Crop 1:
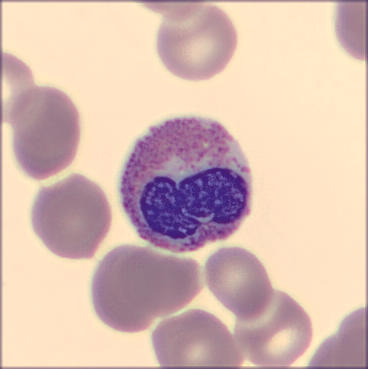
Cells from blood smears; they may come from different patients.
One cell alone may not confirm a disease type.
Eosinophil.
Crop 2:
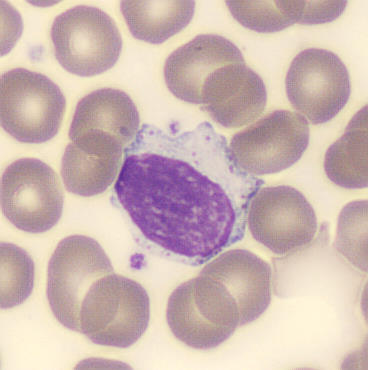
Large granular lymphocyte.
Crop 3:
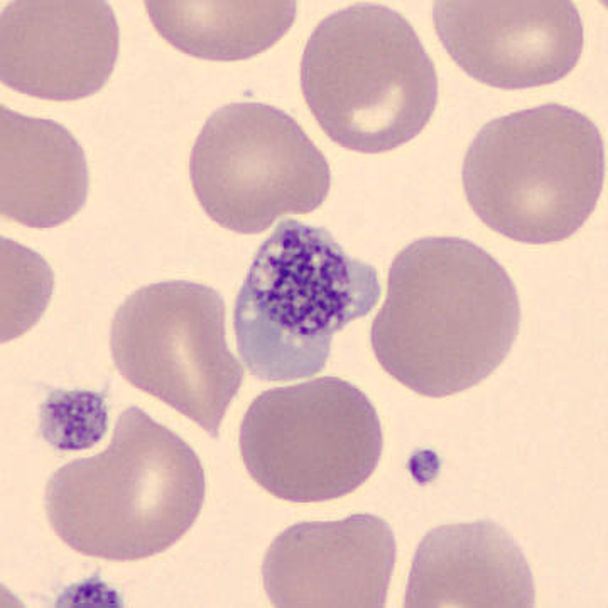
Giant platelet.
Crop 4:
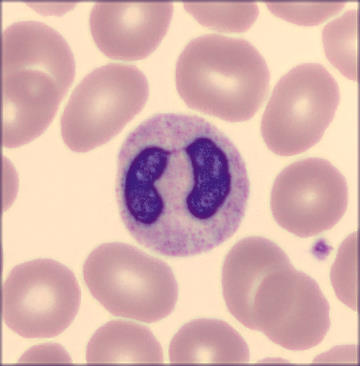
Neutrophil.
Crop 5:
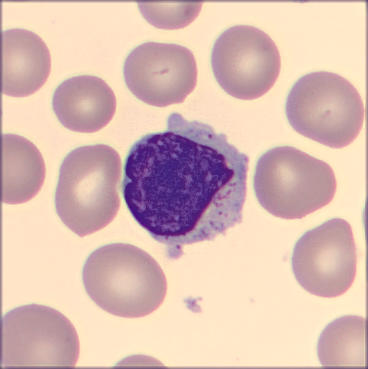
Large granular lymphocyte.
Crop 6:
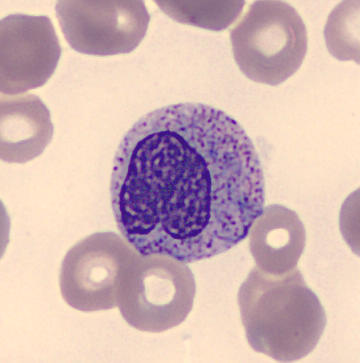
Metamyelocyte.